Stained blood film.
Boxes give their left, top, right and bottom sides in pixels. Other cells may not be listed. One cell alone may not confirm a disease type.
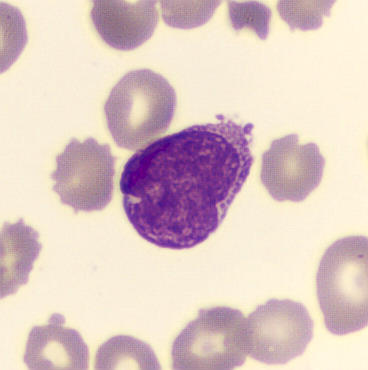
left=118, top=117, right=257, bottom=253: acute promyelocytic leukemia (AML-M3) cell